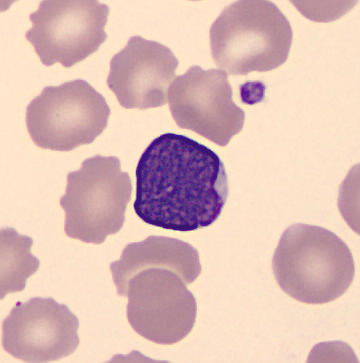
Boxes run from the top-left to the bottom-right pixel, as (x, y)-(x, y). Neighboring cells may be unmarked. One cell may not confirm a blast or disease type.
Stained blood film.
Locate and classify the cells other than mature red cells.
Follicular lymphoma cell: (131, 131)-(228, 233)